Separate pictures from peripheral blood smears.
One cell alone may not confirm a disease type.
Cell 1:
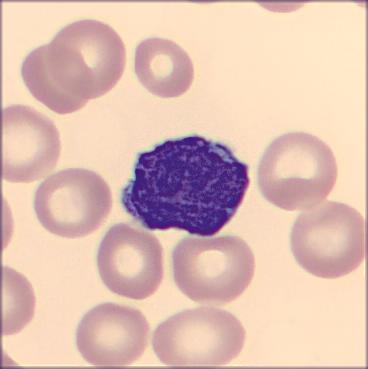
Lymphoblast.
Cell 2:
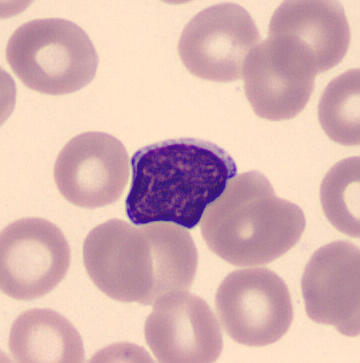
Chronic lymphocytic leukemia cell.